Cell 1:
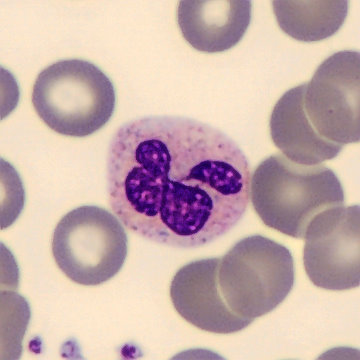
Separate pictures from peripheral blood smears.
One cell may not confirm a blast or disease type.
Neutrophil.
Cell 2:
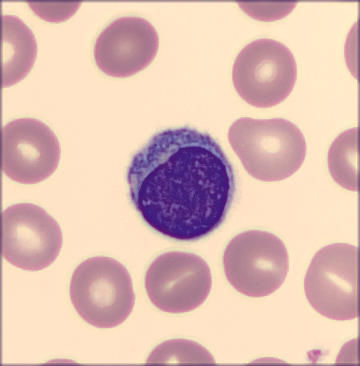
Lymphocyte.
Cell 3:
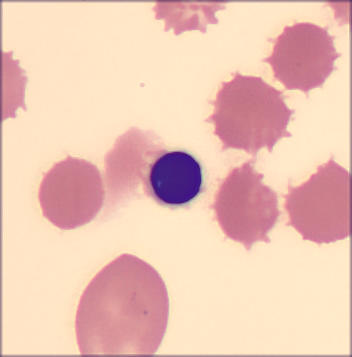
Erythroblast.